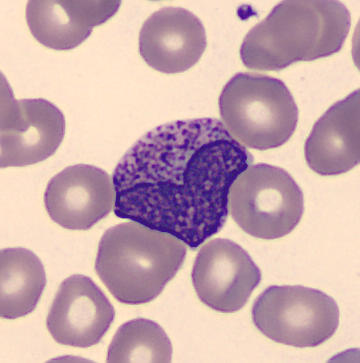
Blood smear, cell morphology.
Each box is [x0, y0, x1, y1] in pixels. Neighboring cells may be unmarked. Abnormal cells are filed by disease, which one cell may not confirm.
Metamyelocyte: [110, 115, 252, 249]